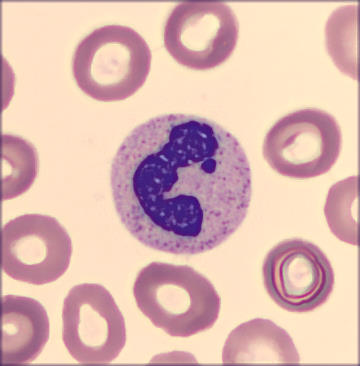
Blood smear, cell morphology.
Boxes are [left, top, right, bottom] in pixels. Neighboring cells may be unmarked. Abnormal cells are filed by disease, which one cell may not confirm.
[109, 112, 253, 259]: neutrophil